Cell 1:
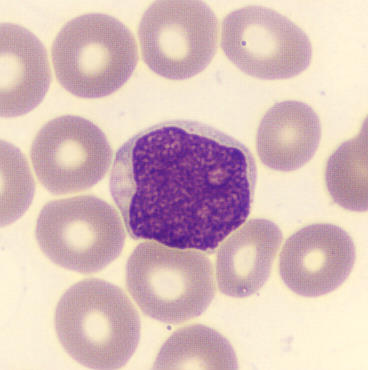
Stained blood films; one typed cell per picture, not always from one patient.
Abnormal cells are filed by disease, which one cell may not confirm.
Myeloblast.
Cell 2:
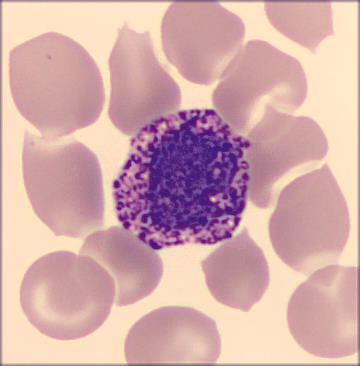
Basophil.
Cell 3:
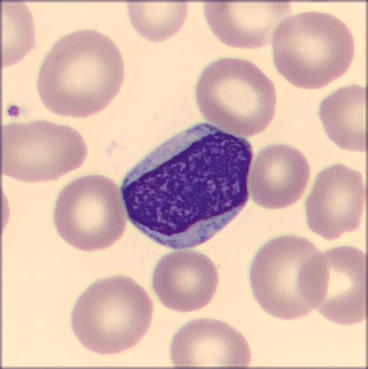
Chronic lymphocytic leukemia cell.
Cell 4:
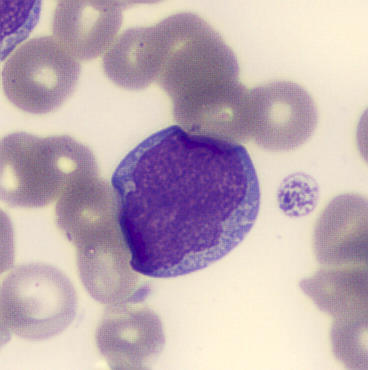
Myeloblast.